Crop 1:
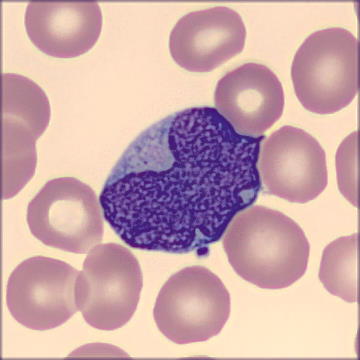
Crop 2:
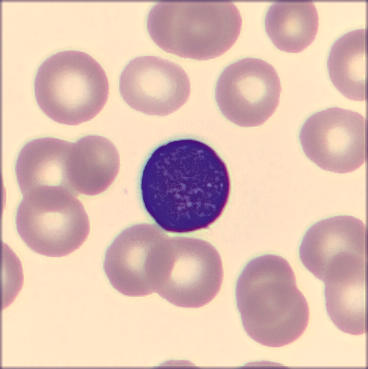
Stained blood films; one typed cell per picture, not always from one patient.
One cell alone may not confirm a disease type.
Crop 1: myeloblast
Crop 2: lymphoblast